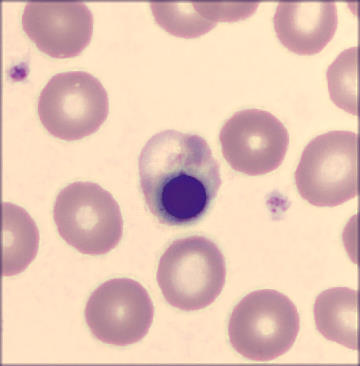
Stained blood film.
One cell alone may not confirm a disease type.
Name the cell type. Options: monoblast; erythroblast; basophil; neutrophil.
Erythroblast.